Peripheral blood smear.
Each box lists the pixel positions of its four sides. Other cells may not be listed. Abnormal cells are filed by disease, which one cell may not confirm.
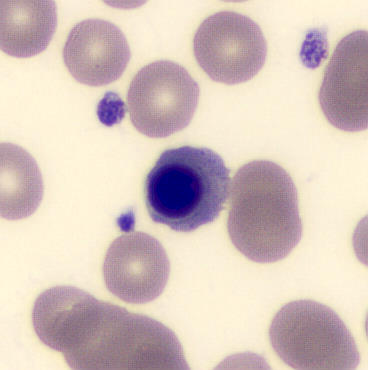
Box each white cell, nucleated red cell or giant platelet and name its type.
Erythroblast: left=142, top=143, right=231, bottom=234